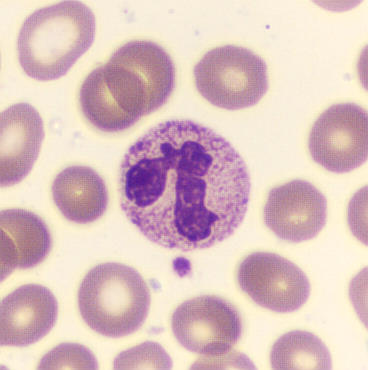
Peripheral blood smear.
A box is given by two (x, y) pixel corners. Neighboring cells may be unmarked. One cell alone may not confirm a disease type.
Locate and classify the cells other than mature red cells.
Neutrophil: (114, 116)-(255, 254)